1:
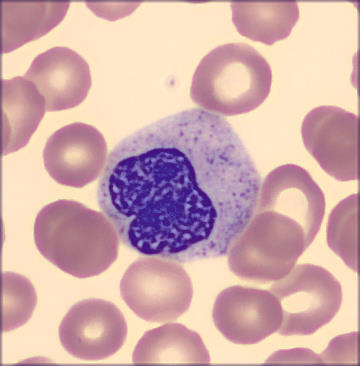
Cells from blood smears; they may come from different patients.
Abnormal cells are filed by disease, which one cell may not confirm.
Metamyelocyte.
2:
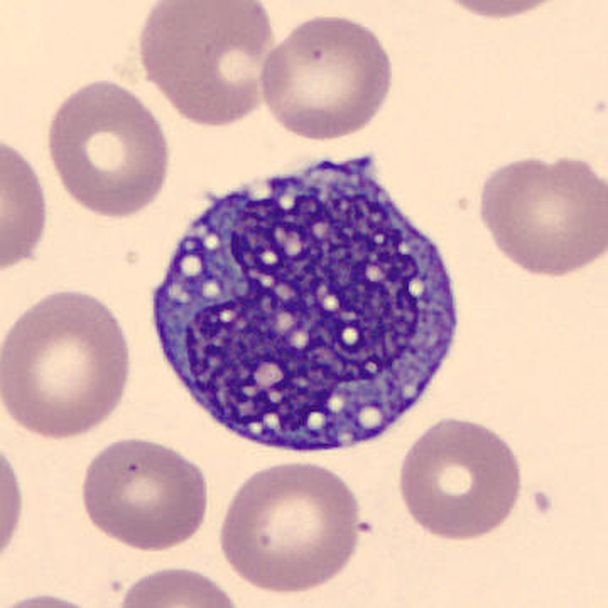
Monocyte.
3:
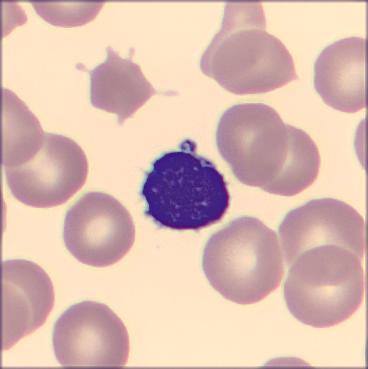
Lymphocyte.
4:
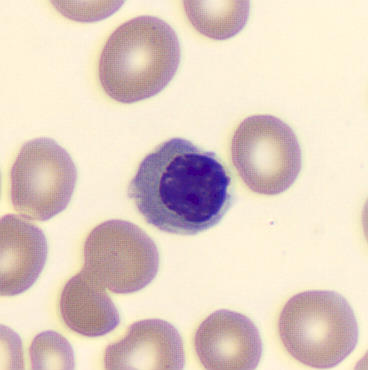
Erythroblast.
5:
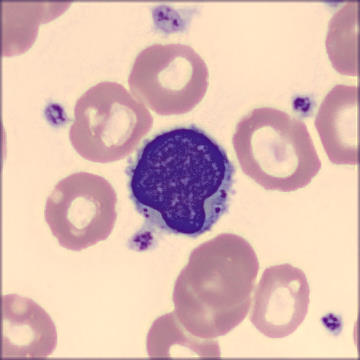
Large granular lymphocyte.
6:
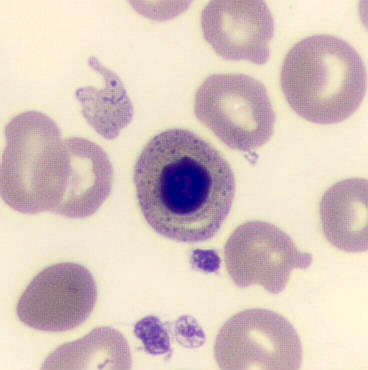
Erythroblast.